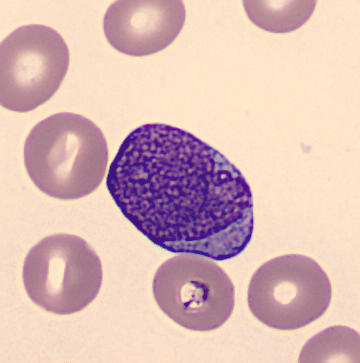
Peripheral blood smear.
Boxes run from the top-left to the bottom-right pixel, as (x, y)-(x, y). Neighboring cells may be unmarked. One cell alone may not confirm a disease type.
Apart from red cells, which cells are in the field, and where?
Monoblast: (103, 119)-(255, 261)